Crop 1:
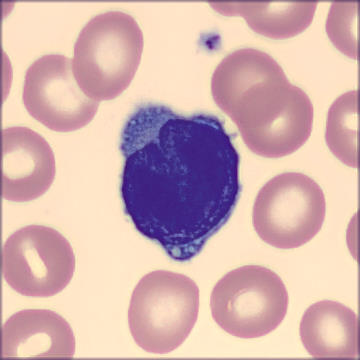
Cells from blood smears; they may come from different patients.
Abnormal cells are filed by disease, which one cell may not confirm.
Sézary cell.
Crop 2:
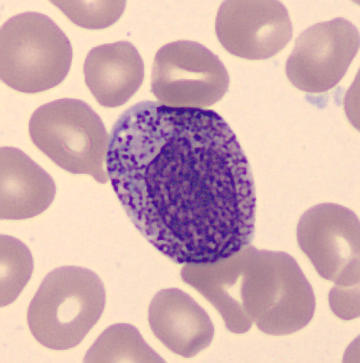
Myelocyte.
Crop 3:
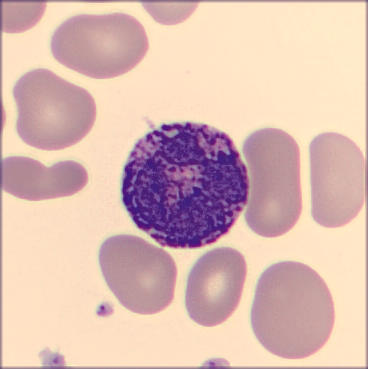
Basophil.
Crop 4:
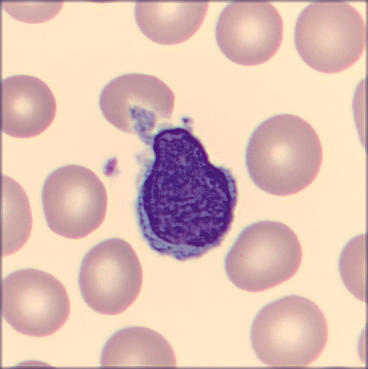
Sézary cell.
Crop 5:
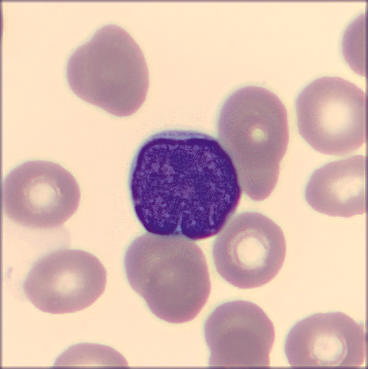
Lymphoblast.
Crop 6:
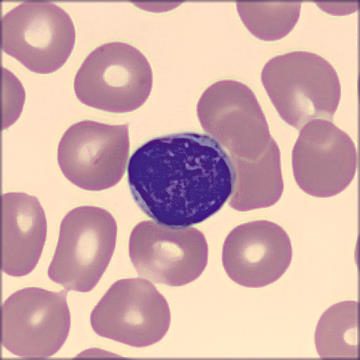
Chronic lymphocytic leukemia cell.